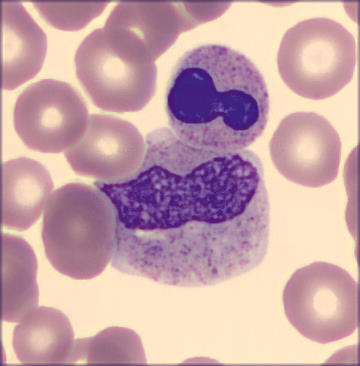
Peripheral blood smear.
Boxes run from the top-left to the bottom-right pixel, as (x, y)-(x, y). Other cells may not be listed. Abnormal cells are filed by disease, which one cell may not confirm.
(95, 129)-(273, 289): metamyelocyte